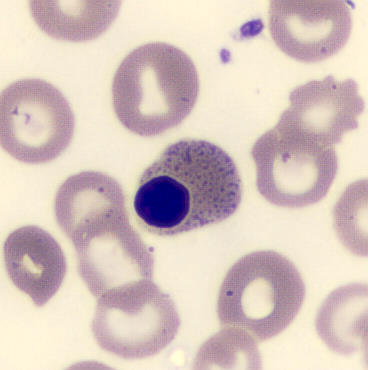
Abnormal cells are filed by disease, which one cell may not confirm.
Blood smear, cell morphology.
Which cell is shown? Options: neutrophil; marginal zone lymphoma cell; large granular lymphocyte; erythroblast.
Erythroblast.